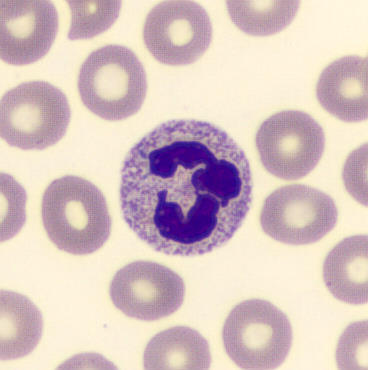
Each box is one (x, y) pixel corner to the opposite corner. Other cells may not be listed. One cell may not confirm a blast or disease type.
Peripheral blood smear.
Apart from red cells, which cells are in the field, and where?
Neutrophil: (115, 116) to (257, 261)